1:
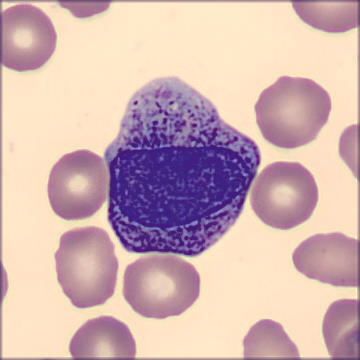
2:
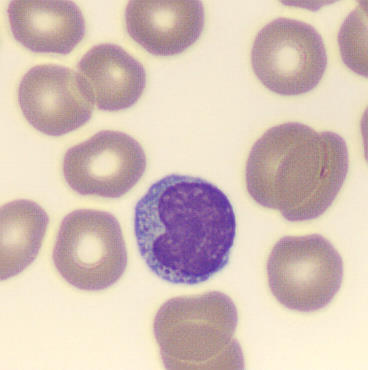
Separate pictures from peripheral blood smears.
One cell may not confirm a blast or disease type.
1: acute promyelocytic leukemia (AML-M3) cell
2: large granular lymphocyte